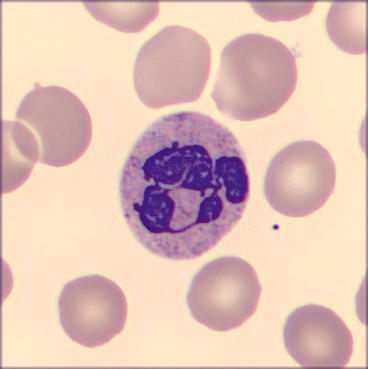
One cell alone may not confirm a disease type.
Peripheral blood smear.
Classified as a neutrophil.